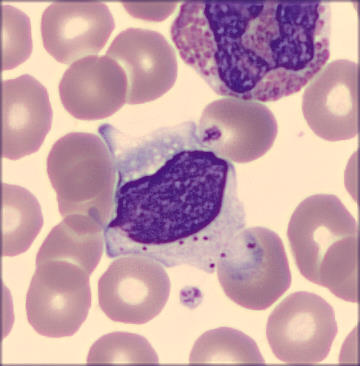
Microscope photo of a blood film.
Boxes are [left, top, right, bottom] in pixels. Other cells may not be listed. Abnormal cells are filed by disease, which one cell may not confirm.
[103, 120, 242, 273]: large granular lymphocyte